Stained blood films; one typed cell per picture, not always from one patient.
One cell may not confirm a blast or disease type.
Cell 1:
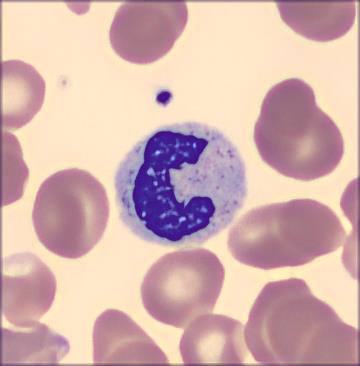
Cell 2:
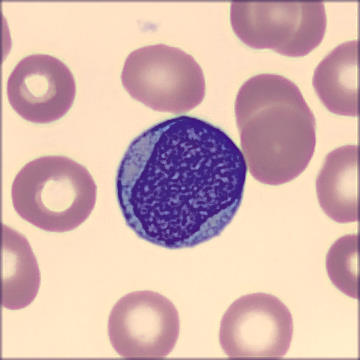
Cell 1: neutrophil
Cell 2: myeloblast